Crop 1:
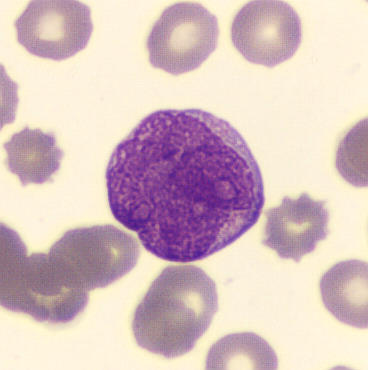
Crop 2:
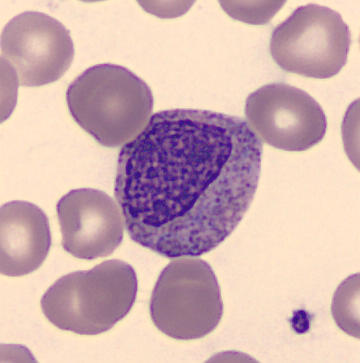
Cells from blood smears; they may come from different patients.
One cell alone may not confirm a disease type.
Crop 1: acute promyelocytic leukemia (AML-M3) cell
Crop 2: myelocyte